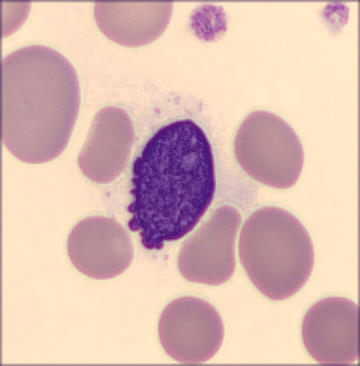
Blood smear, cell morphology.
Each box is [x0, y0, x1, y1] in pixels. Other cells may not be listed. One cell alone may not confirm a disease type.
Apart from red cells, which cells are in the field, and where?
Lysed cell: [125, 115, 217, 248]